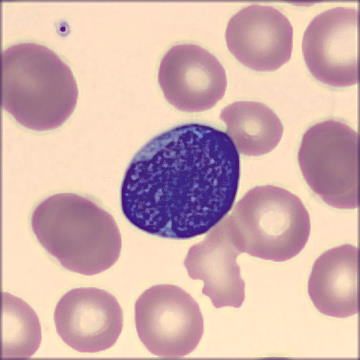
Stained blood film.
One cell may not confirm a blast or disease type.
This is an undifferentiated blast.